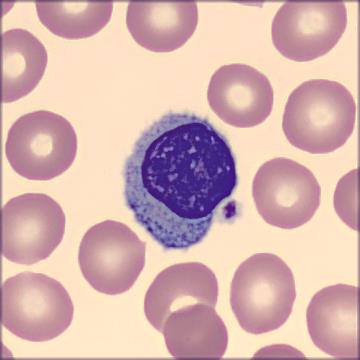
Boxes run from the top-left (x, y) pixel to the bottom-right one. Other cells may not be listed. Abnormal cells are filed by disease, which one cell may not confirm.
Stained blood film.
Large granular lymphocyte: (122, 108) to (239, 248)